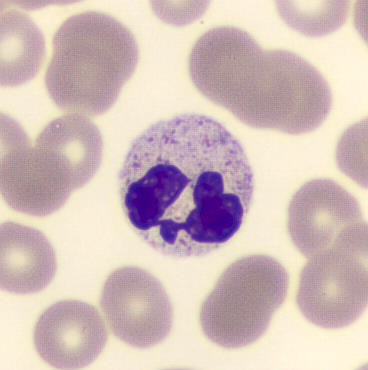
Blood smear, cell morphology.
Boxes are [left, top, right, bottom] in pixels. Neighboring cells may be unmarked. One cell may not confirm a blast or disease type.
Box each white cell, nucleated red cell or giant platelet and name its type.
Neutrophil: [117, 110, 257, 262]